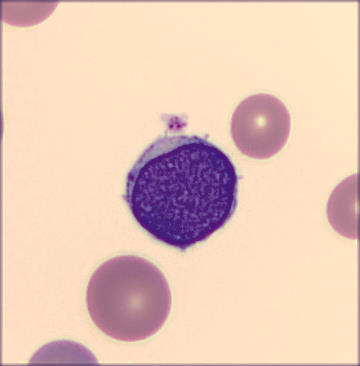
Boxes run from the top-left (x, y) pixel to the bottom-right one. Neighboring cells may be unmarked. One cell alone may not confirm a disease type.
Peripheral blood smear.
Lymphoblast: (123, 133) to (239, 249)